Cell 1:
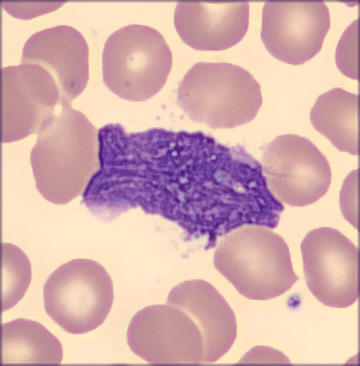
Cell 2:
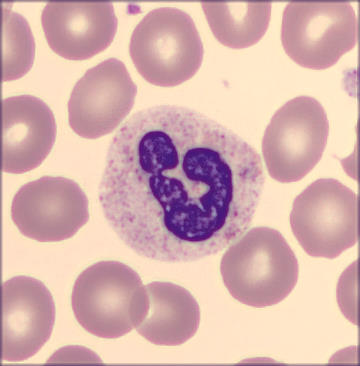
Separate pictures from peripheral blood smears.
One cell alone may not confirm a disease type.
Cell 1: lysed cell
Cell 2: neutrophil